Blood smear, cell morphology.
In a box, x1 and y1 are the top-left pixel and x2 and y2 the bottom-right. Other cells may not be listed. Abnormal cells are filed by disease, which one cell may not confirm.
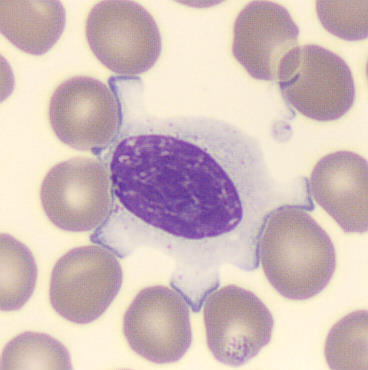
x1=105 y1=114 x2=271 y2=269: large granular lymphocyte